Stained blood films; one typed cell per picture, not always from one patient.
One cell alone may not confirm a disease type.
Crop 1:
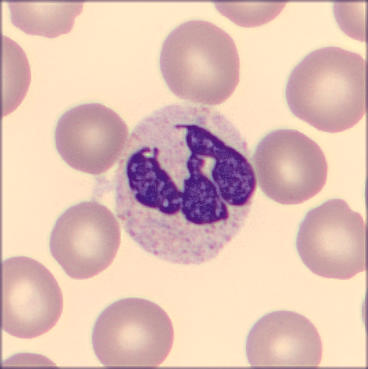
Neutrophil.
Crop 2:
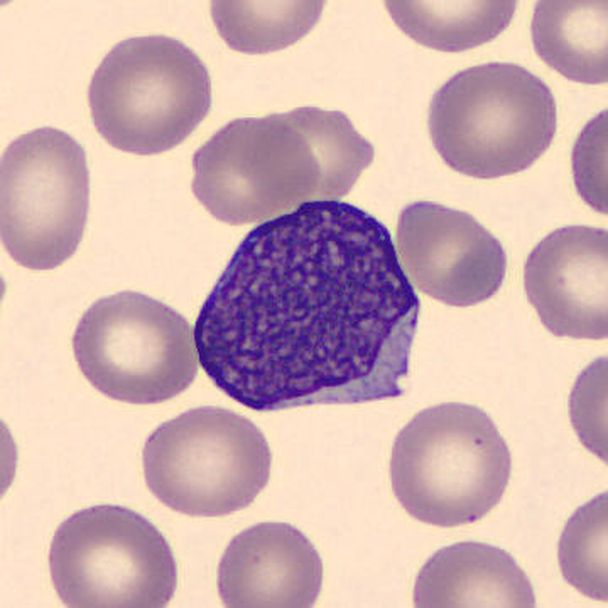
Myeloblast.
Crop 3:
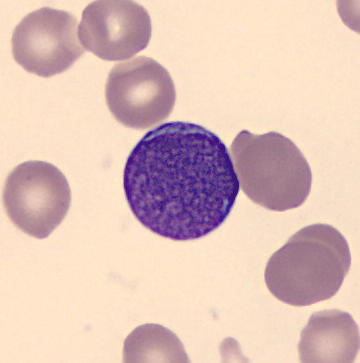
Undifferentiated blast.
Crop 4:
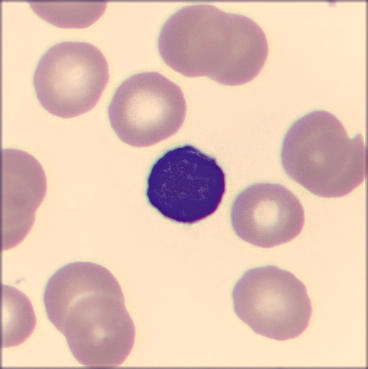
Chronic lymphocytic leukemia cell.
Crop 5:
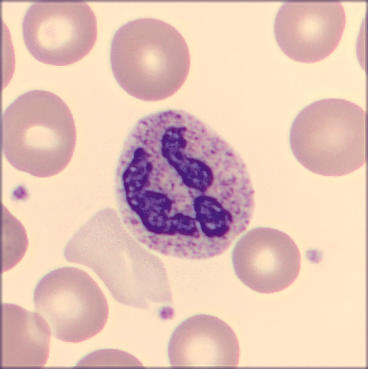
Neutrophil.
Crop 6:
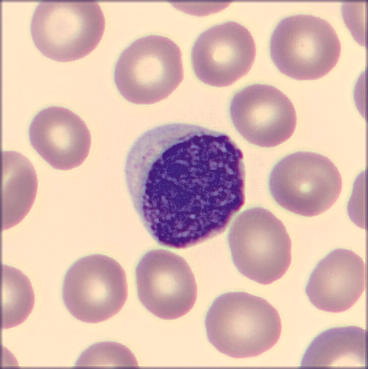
Acute promyelocytic leukemia (AML-M3) cell.
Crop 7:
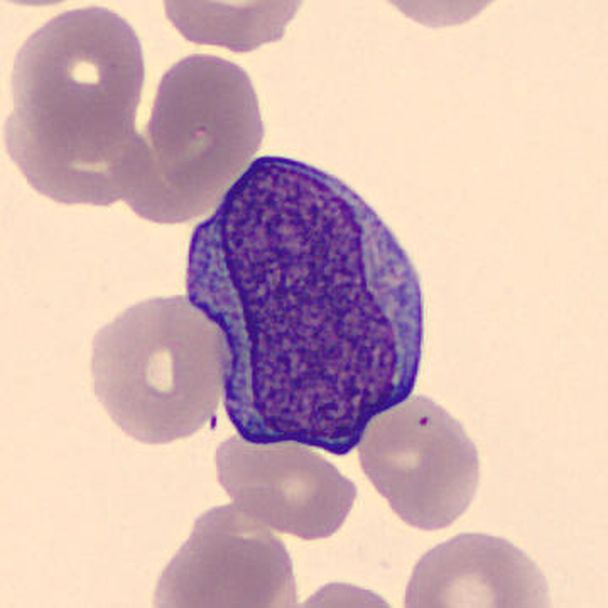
Myeloblast.
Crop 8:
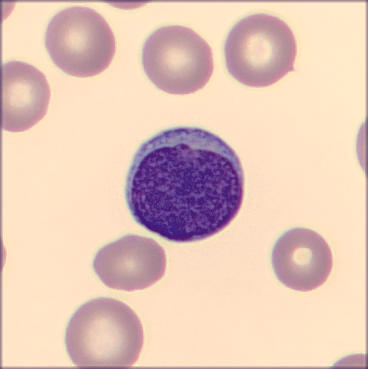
Lymphocyte.